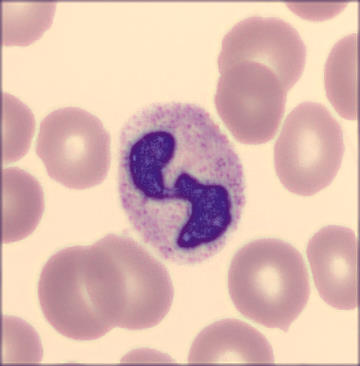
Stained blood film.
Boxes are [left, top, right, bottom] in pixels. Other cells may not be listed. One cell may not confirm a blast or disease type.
Neutrophil: [115, 102, 248, 265]